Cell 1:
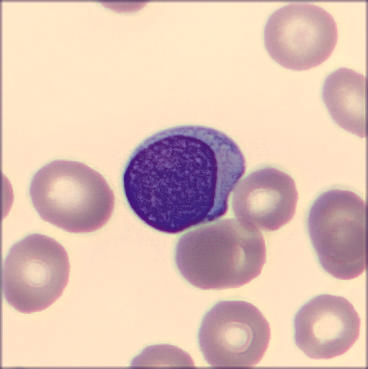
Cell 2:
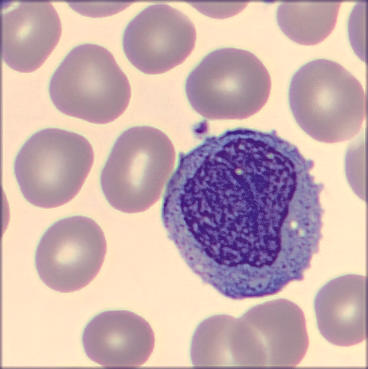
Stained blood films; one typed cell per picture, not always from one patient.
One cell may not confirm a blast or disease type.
Cell 1: lymphocyte
Cell 2: monocyte